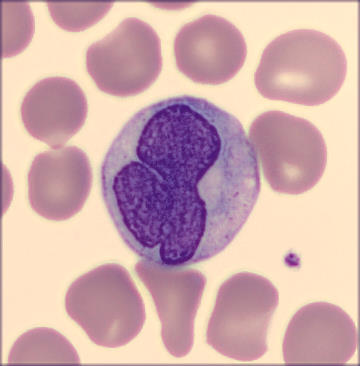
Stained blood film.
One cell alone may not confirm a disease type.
Monocyte.